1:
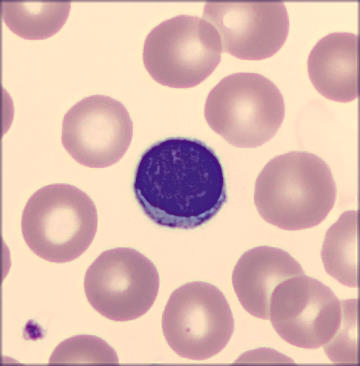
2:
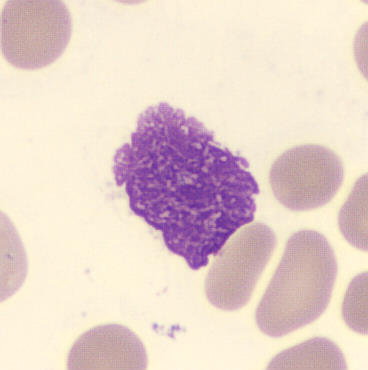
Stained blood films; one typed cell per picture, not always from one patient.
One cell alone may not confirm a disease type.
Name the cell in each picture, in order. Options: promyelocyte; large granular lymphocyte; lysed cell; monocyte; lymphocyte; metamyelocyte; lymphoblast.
1: lymphocyte
2: lysed cell